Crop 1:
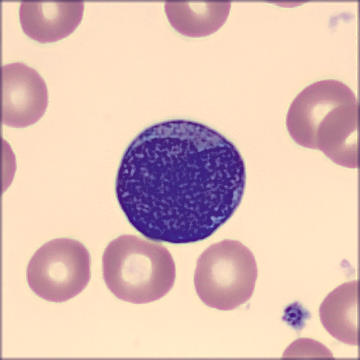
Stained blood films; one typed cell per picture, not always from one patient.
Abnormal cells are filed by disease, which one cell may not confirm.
Acute promyelocytic leukemia (AML-M3) cell.
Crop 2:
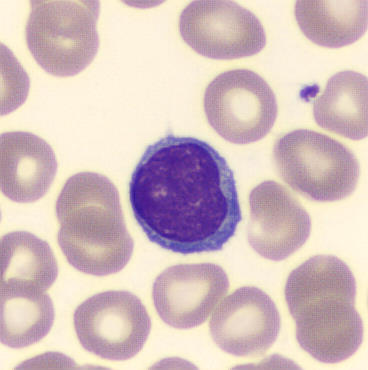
Marginal zone lymphoma cell.